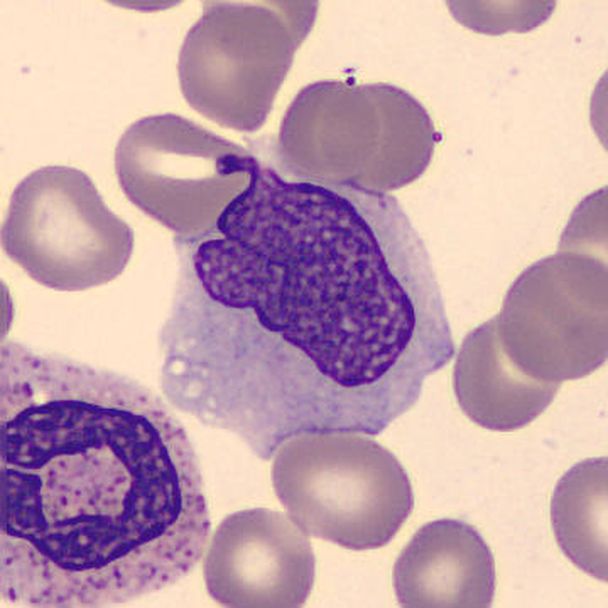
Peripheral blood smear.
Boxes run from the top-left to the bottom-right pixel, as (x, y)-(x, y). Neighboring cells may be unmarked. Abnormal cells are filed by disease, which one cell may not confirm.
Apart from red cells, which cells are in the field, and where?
Neutrophil: (2, 343)-(213, 608)
Monocyte: (153, 164)-(455, 464)